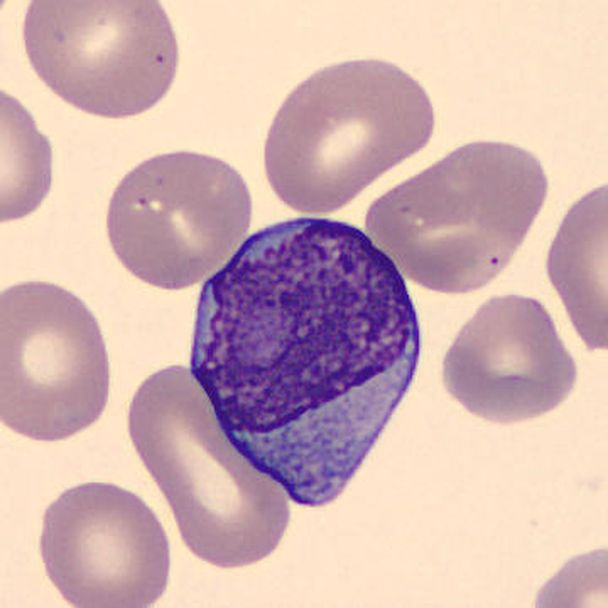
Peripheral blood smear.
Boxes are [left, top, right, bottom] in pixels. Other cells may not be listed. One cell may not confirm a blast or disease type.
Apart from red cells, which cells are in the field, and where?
Myeloblast: [187, 215, 423, 506]